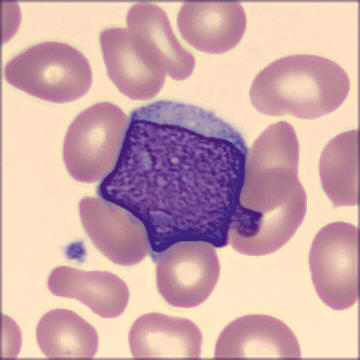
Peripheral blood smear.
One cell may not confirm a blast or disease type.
Undifferentiated blast.